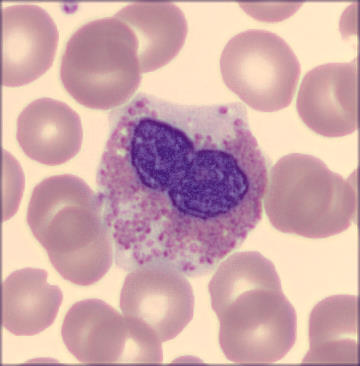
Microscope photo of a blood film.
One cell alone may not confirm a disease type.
This is an eosinophil.